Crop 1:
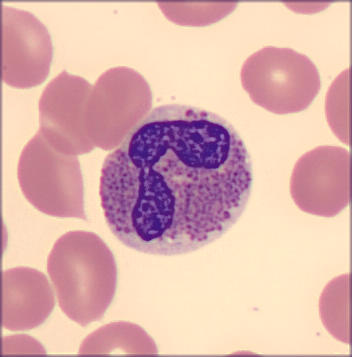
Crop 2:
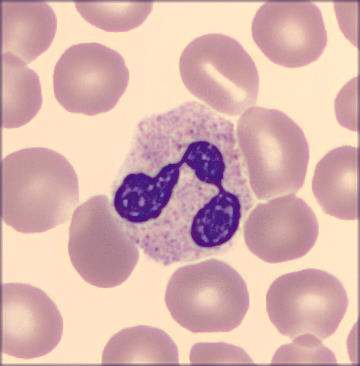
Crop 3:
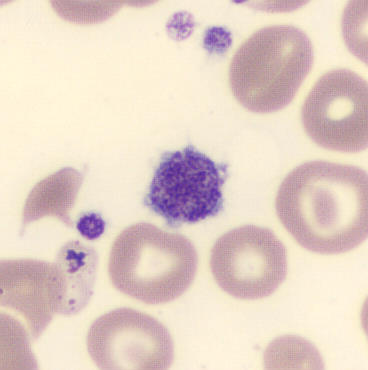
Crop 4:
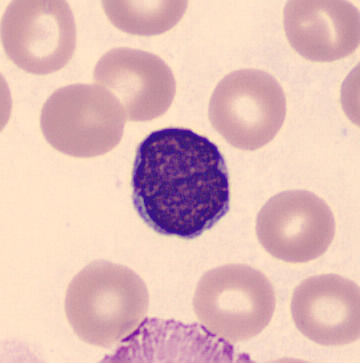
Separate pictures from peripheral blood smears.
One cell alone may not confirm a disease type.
Crop 1: eosinophil
Crop 2: neutrophil
Crop 3: giant platelet
Crop 4: marginal zone lymphoma cell